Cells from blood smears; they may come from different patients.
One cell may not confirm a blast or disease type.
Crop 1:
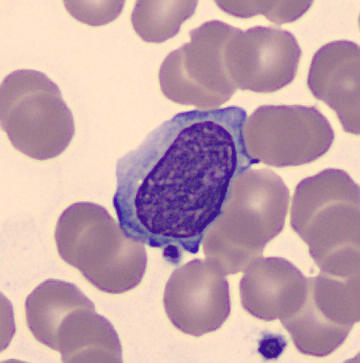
Hyperbasophilic/activated lymphocyte.
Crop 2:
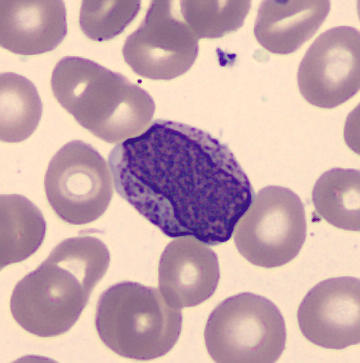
Myelocyte.